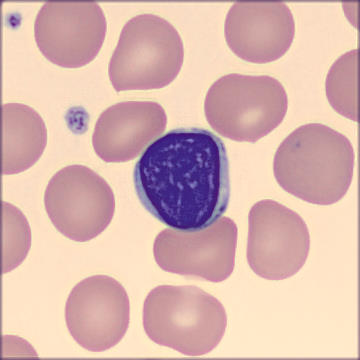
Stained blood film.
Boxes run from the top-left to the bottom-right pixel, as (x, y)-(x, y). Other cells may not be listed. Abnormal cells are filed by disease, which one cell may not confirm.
(133, 124)-(231, 229): chronic lymphocytic leukemia cell